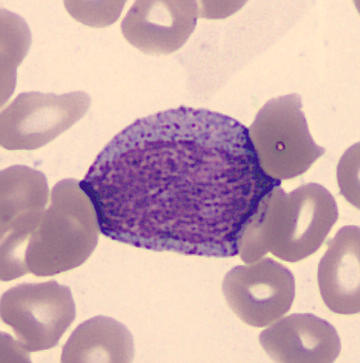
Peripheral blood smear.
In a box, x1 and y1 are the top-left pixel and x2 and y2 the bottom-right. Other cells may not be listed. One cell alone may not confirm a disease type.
Promyelocyte: x1=81 y1=101 x2=276 y2=256